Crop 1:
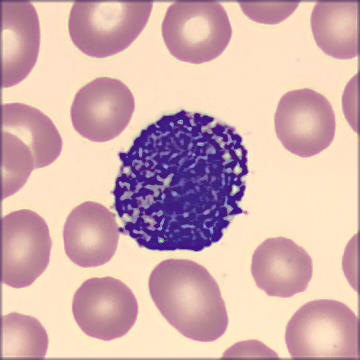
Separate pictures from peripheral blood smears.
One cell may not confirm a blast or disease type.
Basophil.
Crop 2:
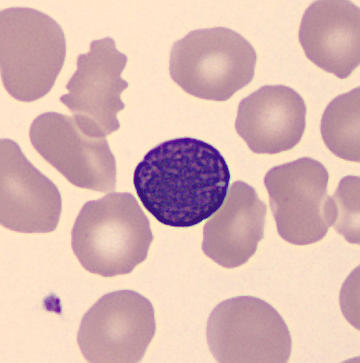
Follicular lymphoma cell.